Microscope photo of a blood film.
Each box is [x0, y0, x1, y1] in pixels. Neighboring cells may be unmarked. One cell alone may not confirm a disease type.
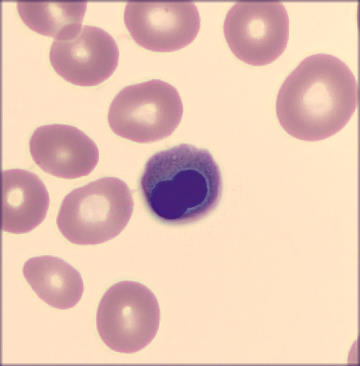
Erythroblast: [138, 143, 224, 224]